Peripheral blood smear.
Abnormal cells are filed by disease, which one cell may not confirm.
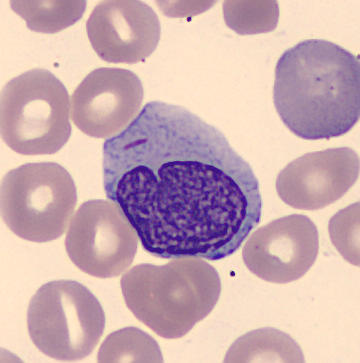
Cell type: myeloblast.